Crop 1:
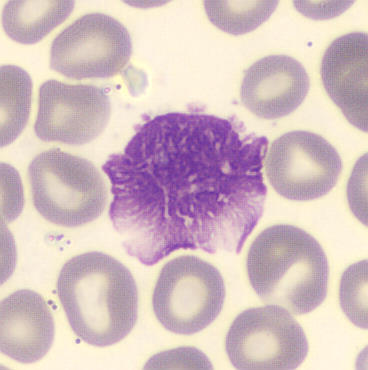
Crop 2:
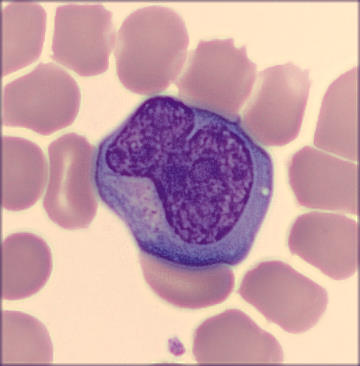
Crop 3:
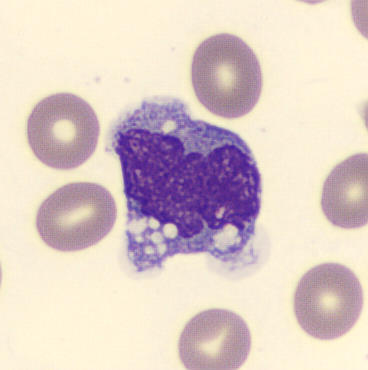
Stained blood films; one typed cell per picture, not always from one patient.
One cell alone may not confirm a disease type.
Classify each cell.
Crop 1: lysed cell
Crop 2: hyperbasophilic/activated lymphocyte
Crop 3: monocyte